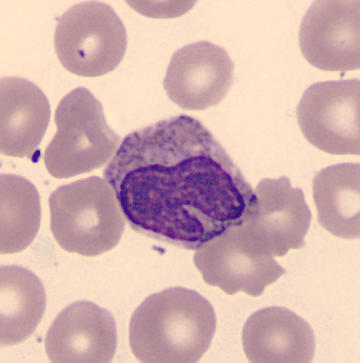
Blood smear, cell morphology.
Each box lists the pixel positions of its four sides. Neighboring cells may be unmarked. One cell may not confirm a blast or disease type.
Metamyelocyte: left=102, top=114, right=252, bottom=253